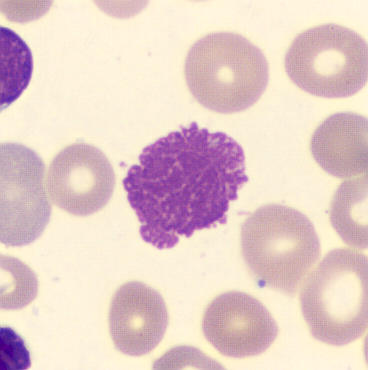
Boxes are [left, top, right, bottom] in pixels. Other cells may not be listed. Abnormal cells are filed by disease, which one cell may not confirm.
Stained blood film.
Lysed cell: [122, 122, 249, 249]